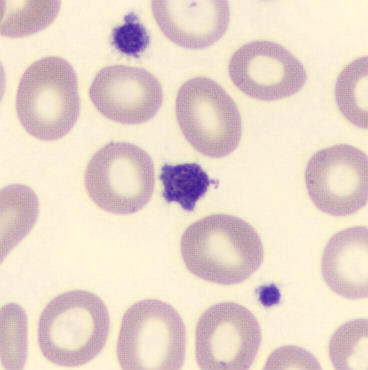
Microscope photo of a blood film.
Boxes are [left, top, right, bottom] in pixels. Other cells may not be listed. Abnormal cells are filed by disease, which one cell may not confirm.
[151, 140, 221, 215]: giant platelet